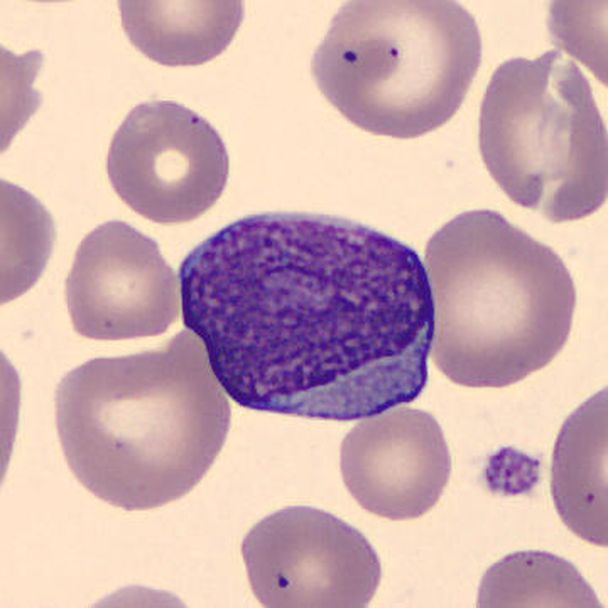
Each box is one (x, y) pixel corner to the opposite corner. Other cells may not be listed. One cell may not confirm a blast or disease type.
Stained blood film.
(175, 205) to (434, 425): myeloblast